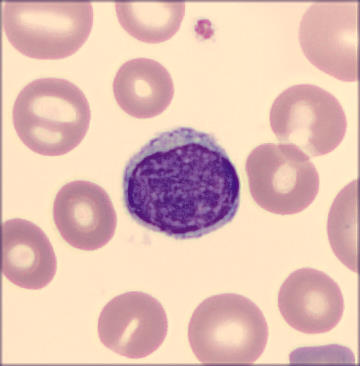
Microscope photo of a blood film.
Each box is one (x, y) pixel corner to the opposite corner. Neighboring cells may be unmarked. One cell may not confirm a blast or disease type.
Chronic lymphocytic leukemia cell: (121, 125) to (241, 239)